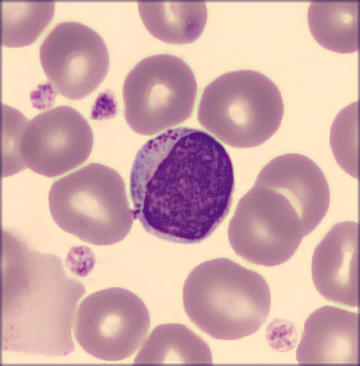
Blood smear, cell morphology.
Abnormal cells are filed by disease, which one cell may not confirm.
Classified as a large granular lymphocyte.